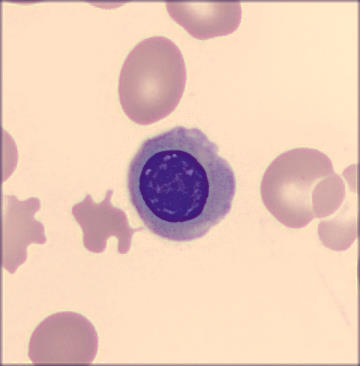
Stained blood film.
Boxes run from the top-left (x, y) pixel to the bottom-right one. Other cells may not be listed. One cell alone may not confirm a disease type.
Erythroblast: (126, 124) to (236, 243)